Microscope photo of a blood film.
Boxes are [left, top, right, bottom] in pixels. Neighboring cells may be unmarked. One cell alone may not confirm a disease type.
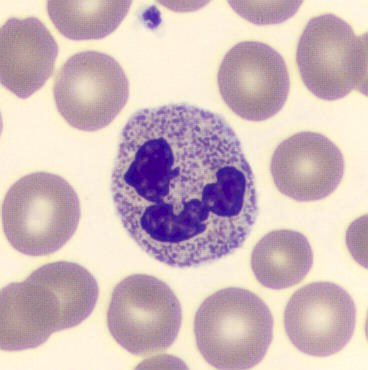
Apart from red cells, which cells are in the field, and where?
Neutrophil: [108, 101, 260, 270]